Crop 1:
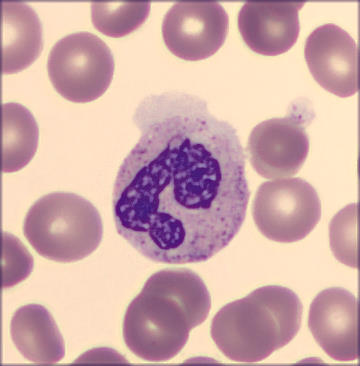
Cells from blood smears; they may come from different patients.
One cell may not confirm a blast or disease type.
Neutrophil.
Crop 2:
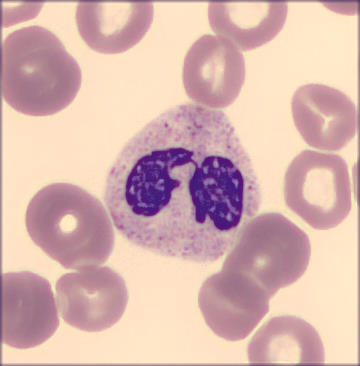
Neutrophil.
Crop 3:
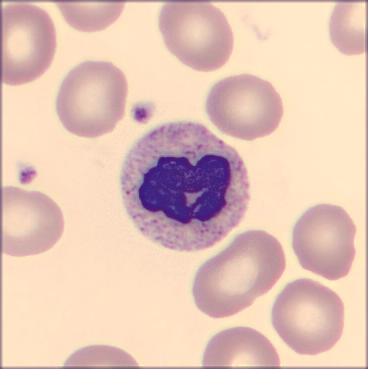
Neutrophil.